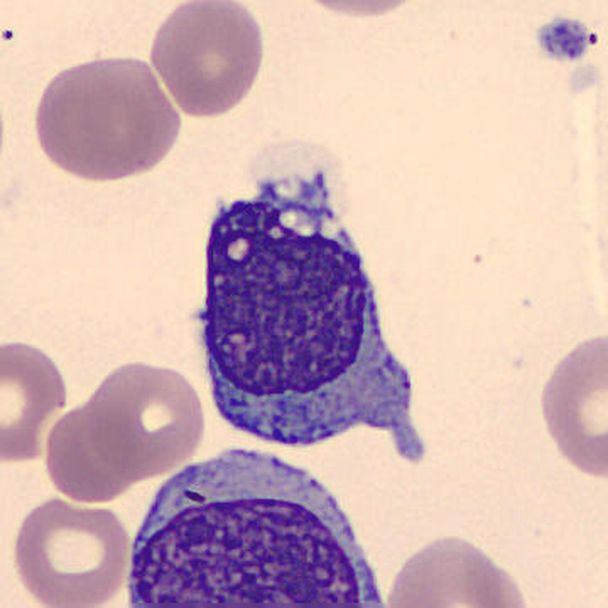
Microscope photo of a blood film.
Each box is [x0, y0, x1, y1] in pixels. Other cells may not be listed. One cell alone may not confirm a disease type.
Monoblast: [196, 143, 415, 454]